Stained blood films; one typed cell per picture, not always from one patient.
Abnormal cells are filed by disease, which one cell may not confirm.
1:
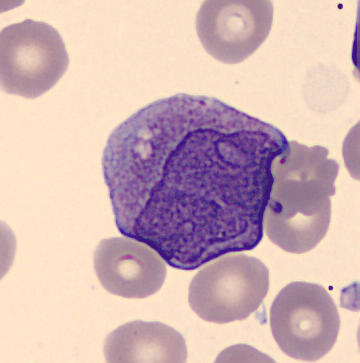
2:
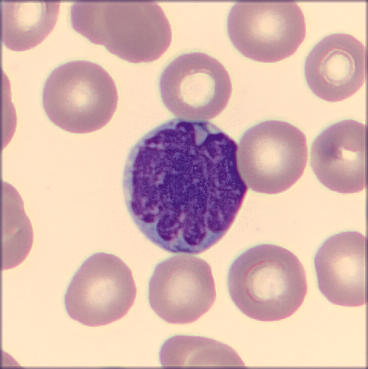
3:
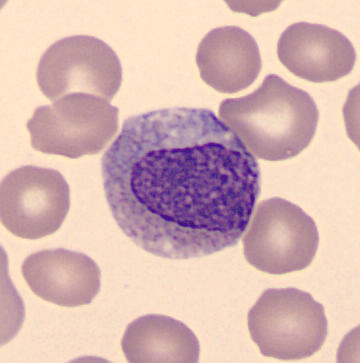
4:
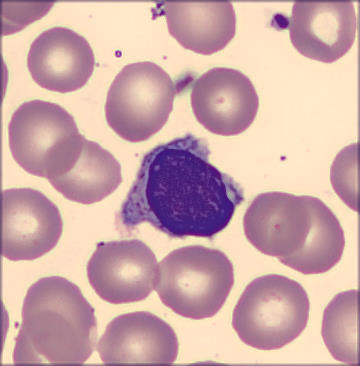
1: acute promyelocytic leukemia (AML-M3) cell
2: lymphoblast
3: myelocyte
4: large granular lymphocyte